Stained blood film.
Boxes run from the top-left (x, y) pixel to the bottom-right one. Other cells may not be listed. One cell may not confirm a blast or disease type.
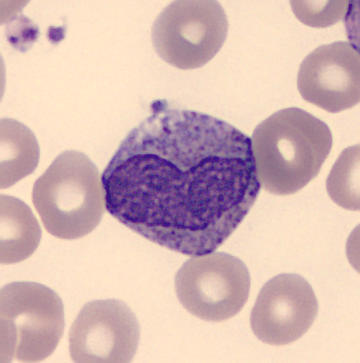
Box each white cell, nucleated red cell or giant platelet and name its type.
Metamyelocyte: (100, 100) to (261, 256)